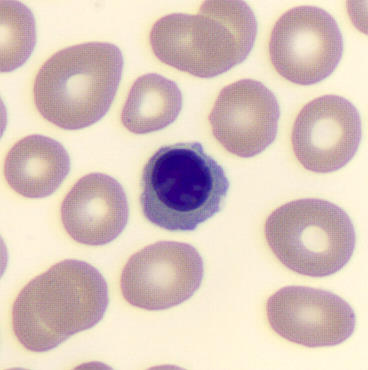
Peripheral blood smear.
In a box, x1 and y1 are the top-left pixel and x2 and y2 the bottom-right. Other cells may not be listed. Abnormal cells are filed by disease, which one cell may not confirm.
x1=137 y1=138 x2=232 y2=232: erythroblast